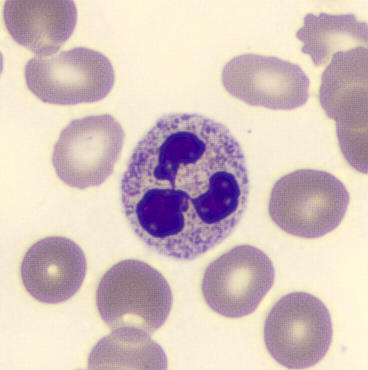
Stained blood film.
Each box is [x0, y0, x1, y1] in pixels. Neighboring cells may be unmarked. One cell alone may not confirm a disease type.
Neutrophil: [118, 107, 254, 261]